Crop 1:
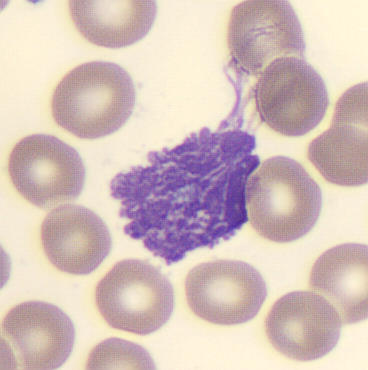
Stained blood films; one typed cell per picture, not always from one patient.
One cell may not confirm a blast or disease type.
Lysed cell.
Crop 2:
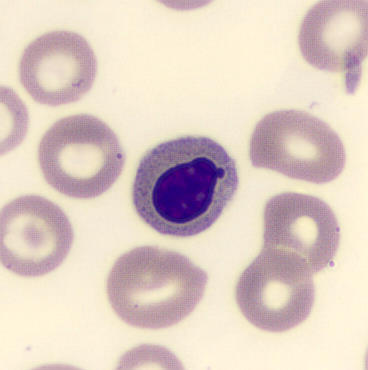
Erythroblast.
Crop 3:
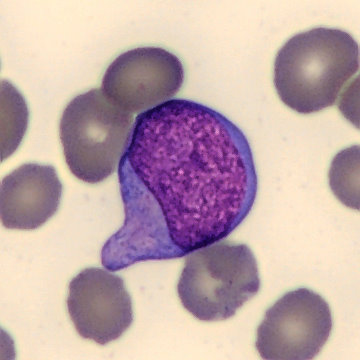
Undifferentiated blast.
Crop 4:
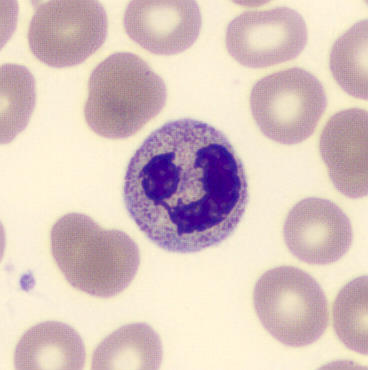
Neutrophil.
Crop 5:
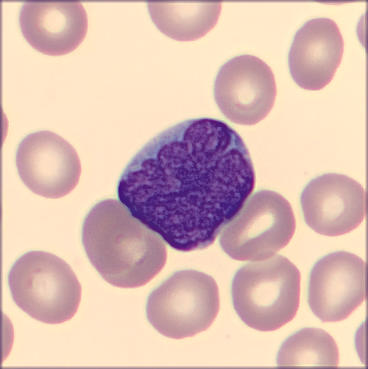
Lymphoblast.
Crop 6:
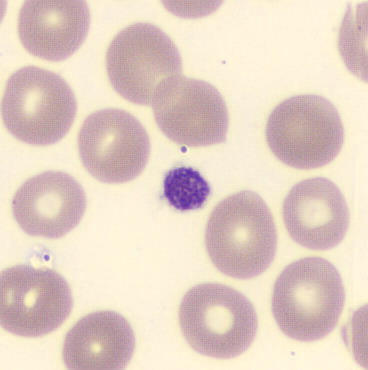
Giant platelet.